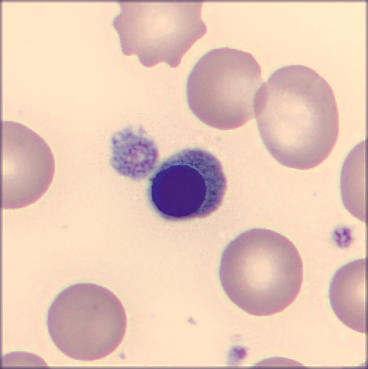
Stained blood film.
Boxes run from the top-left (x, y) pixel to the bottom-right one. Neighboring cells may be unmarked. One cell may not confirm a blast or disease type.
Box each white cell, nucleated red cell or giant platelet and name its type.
Erythroblast: (145, 145) to (227, 221)